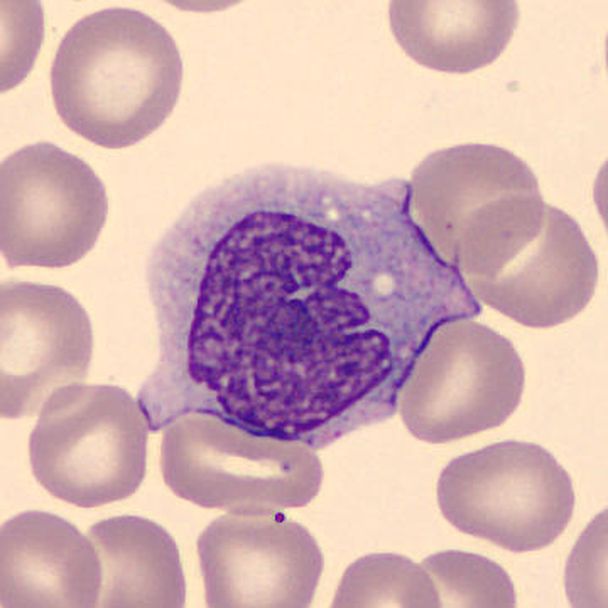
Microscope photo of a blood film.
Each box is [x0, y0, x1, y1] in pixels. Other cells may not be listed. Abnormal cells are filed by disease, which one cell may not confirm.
Monocyte: [139, 161, 475, 454]